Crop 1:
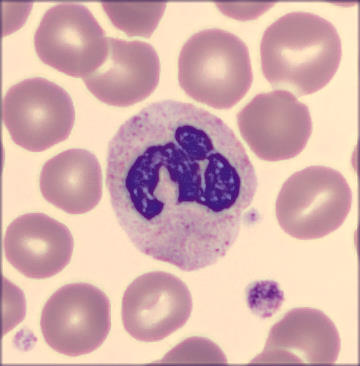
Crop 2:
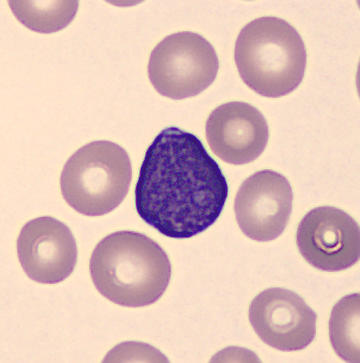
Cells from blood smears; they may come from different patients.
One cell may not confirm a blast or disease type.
Crop 1: neutrophil
Crop 2: lymphoblast